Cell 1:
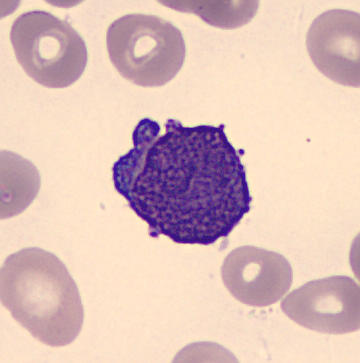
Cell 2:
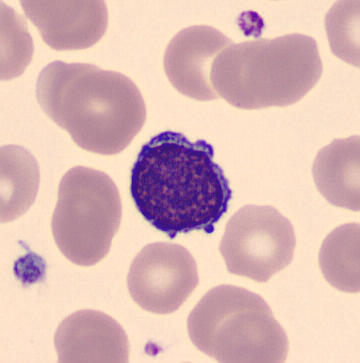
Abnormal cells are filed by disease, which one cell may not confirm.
Stained blood films; one typed cell per picture, not always from one patient.
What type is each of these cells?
Cell 1: acute promyelocytic leukemia (AML-M3) cell
Cell 2: lymphocyte